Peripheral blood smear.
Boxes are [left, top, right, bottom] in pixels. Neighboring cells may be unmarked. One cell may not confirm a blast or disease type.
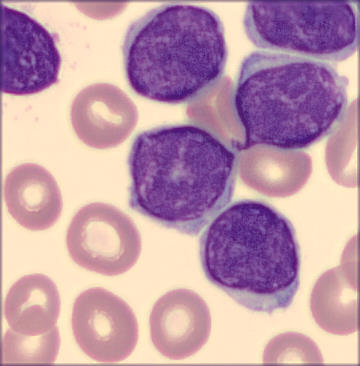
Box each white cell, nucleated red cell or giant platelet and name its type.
Lysed cell: [2, 4, 78, 92]
Chronic lymphocytic leukemia cell: [118, 1, 229, 93]
Chronic lymphocytic leukemia cell: [125, 122, 238, 235]
Chronic lymphocytic leukemia cell: [198, 198, 302, 313]
Chronic lymphocytic leukemia cell: [233, 52, 346, 146]
Chronic lymphocytic leukemia cell: [240, 0, 357, 64]
6 cells are marked: chronic lymphocytic leukemia cell (5) and lysed cell (1).